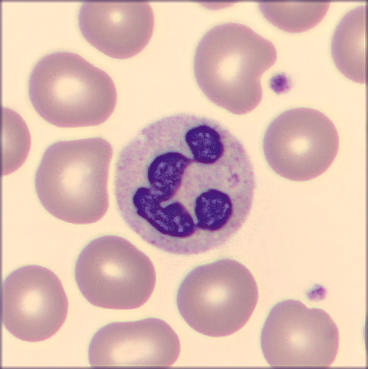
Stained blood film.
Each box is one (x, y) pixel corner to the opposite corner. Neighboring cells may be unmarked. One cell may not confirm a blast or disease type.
Neutrophil: (113, 112) to (256, 259)